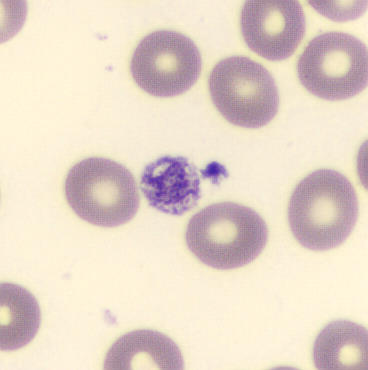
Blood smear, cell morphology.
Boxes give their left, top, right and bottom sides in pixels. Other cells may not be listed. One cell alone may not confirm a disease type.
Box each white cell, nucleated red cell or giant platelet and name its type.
Giant platelet: left=132, top=147, right=197, bottom=226